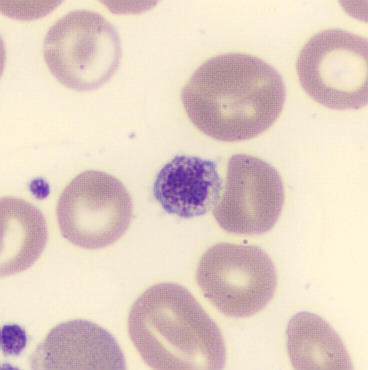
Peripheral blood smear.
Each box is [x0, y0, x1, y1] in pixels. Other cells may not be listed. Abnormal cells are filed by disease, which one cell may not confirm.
Giant platelet: [146, 142, 223, 229]